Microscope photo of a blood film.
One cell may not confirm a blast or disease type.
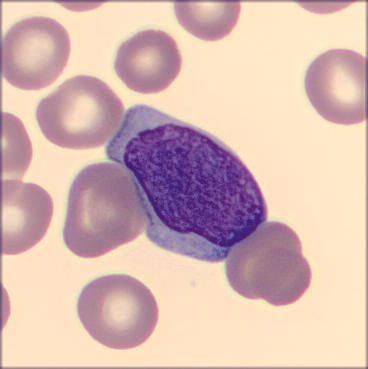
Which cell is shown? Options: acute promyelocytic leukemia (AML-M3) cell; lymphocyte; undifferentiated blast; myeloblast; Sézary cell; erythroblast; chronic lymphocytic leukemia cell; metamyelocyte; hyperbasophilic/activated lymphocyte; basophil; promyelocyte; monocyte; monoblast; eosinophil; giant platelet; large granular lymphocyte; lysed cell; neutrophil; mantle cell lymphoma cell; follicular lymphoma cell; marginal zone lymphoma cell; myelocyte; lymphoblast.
Myeloblast.